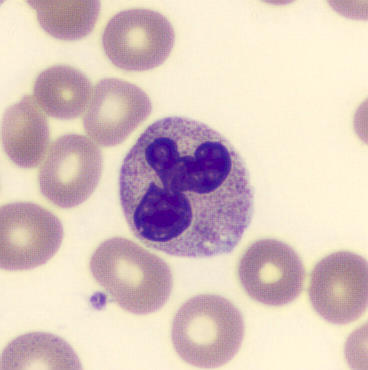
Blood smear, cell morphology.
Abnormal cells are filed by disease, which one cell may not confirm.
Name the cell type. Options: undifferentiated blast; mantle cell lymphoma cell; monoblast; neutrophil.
Neutrophil.